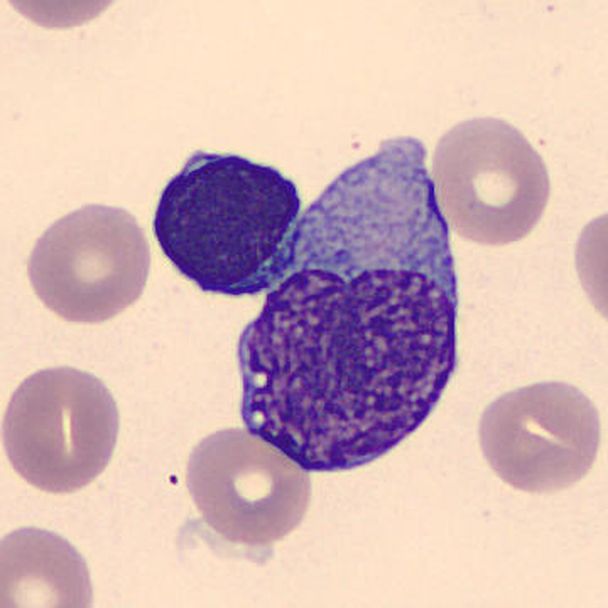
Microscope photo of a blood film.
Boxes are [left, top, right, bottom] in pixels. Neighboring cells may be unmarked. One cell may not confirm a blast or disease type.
Monoblast: [234, 138, 461, 476]